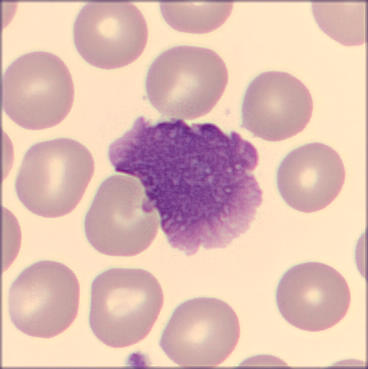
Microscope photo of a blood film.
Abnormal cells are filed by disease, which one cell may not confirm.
The cell is a lysed cell.